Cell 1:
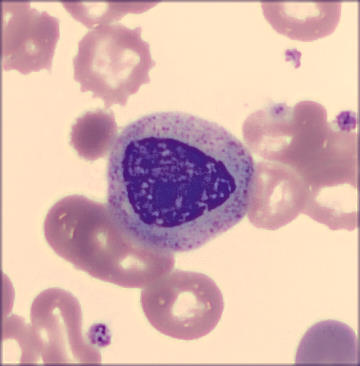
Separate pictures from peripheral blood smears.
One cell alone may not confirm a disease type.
Myelocyte.
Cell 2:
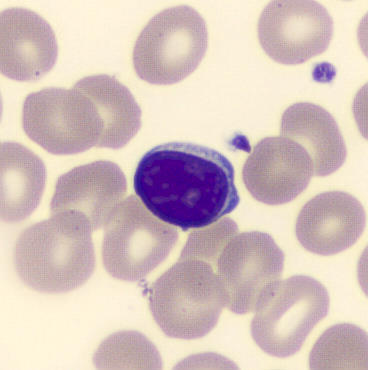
Chronic lymphocytic leukemia cell.
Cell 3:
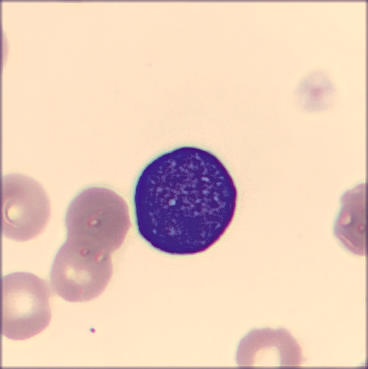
Lymphoblast.